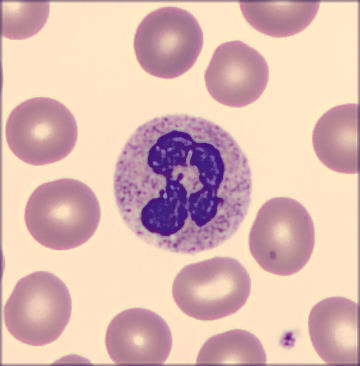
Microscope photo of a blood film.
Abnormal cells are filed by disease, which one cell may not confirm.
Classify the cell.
Neutrophil.